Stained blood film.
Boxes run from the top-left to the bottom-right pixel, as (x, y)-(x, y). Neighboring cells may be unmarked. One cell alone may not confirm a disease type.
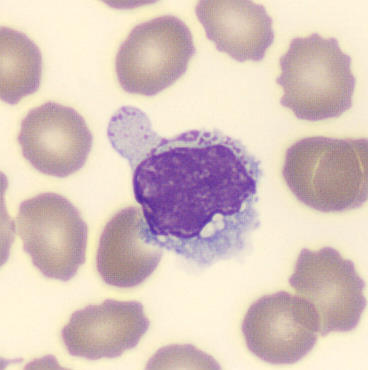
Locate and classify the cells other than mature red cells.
Large granular lymphocyte: (129, 124)-(263, 270)